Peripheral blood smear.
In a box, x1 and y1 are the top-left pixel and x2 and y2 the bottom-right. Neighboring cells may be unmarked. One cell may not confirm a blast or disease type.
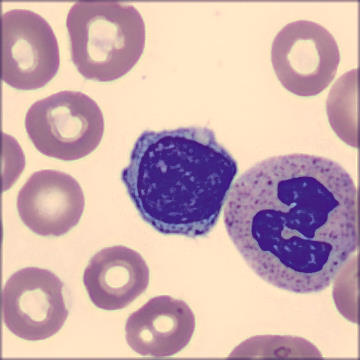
Lymphocyte: x1=122 y1=123 x2=237 y2=238